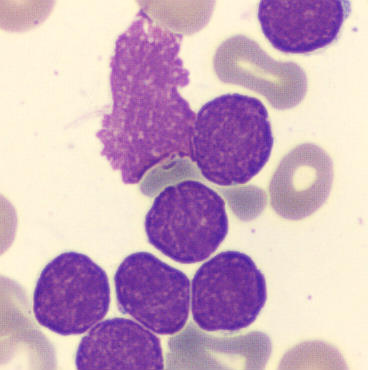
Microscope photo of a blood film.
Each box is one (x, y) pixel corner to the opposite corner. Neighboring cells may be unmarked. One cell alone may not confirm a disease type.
Follicular lymphoma cell: (31, 247) to (111, 333)
Lysed cell: (86, 7) to (193, 156)
Follicular lymphoma cell: (112, 248) to (191, 333)
Follicular lymphoma cell: (141, 178) to (229, 263)
Follicular lymphoma cell: (188, 247) to (271, 334)
Follicular lymphoma cell: (195, 70) to (294, 171)
Follicular lymphoma cell: (260, 0) to (342, 60)
7 cells are marked: follicular lymphoma cell (6) and lysed cell (1).